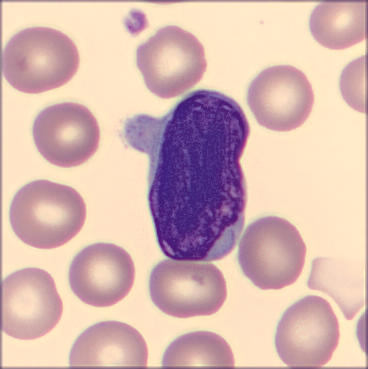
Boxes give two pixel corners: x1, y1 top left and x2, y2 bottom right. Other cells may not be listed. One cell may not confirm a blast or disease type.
Peripheral blood smear.
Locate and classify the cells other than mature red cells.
Sézary cell: x1=144 y1=88 x2=250 y2=261